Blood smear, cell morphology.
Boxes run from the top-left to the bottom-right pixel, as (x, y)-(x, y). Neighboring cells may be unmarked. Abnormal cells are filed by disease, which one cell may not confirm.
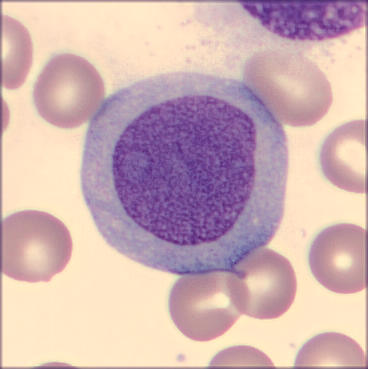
(79, 68)-(286, 278): monoblast